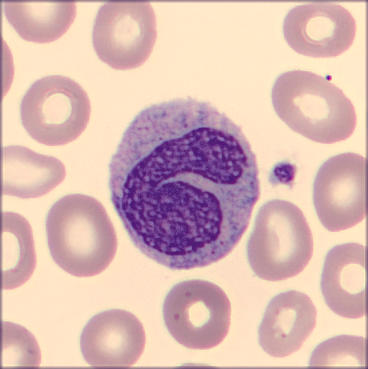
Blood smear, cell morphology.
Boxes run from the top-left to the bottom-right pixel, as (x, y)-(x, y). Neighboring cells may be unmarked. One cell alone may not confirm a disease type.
(105, 99)-(260, 272): monocyte